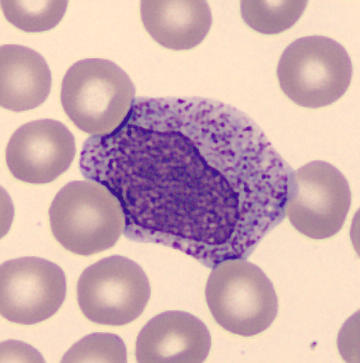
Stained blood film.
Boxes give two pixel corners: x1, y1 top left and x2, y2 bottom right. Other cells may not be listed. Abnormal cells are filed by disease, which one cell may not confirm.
Promyelocyte: x1=80 y1=91 x2=293 y2=270